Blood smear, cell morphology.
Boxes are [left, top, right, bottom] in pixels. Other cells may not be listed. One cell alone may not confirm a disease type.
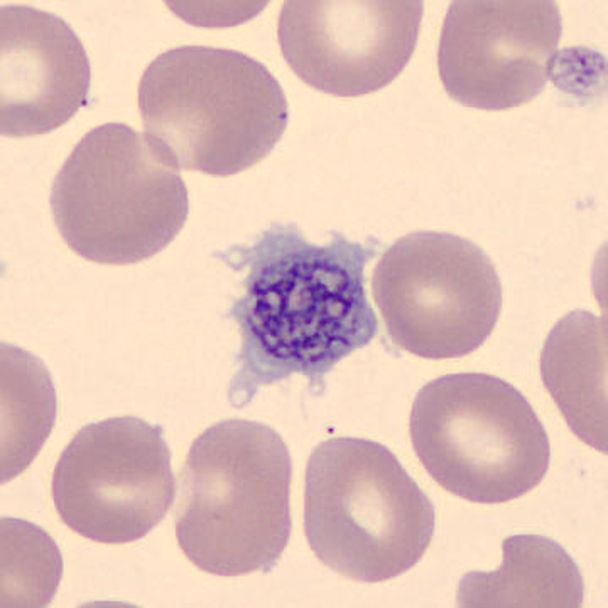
Giant platelet: [223, 223, 376, 397]